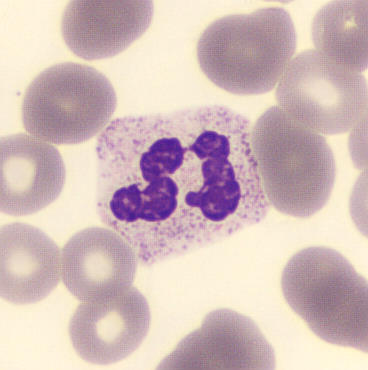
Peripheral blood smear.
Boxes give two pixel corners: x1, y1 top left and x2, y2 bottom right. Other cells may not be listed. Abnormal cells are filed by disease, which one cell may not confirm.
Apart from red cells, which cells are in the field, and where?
Neutrophil: x1=95 y1=100 x2=267 y2=267